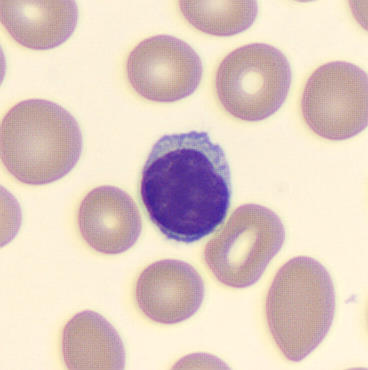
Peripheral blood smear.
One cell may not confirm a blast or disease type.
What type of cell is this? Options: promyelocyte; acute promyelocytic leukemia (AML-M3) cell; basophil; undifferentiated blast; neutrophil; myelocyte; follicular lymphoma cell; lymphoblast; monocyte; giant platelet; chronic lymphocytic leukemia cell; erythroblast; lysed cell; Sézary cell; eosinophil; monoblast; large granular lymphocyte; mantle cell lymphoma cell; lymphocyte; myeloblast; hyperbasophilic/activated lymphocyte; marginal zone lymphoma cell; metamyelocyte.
Chronic lymphocytic leukemia cell.